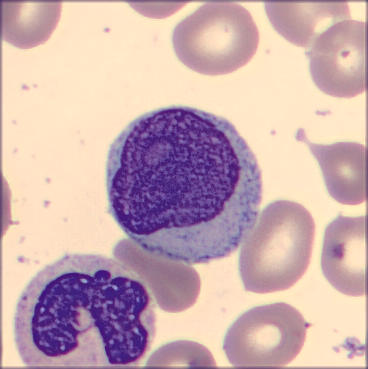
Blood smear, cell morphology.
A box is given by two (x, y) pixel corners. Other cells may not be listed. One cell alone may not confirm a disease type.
(8, 251)-(163, 369): neutrophil
(103, 105)-(262, 266): monoblast